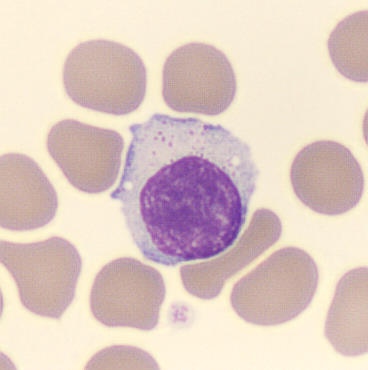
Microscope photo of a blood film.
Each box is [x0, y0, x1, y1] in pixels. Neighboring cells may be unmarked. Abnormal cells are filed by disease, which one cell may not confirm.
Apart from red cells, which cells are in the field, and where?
Large granular lymphocyte: [115, 110, 258, 268]